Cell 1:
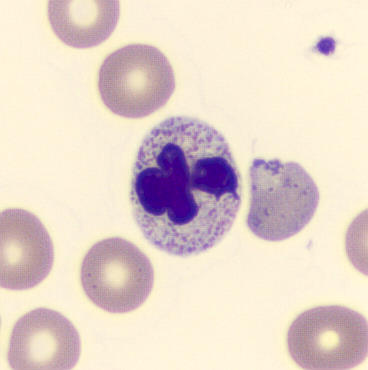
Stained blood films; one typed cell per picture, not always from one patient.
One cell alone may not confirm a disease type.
Neutrophil.
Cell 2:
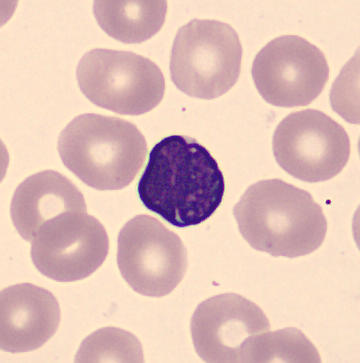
Follicular lymphoma cell.
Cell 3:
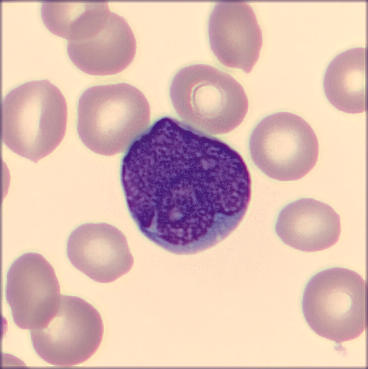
Lymphoblast.
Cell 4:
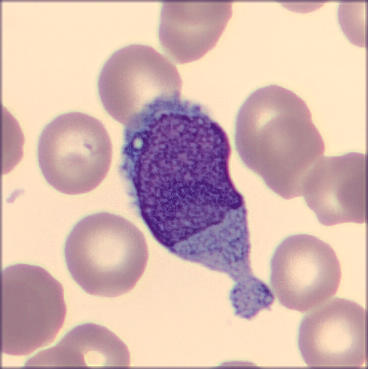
Monocyte.
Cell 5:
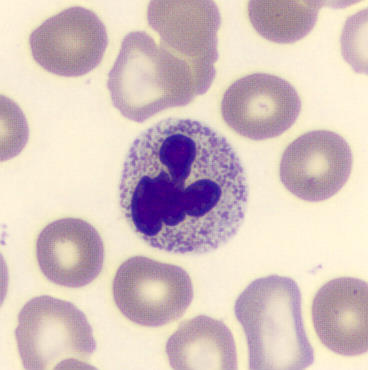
Neutrophil.
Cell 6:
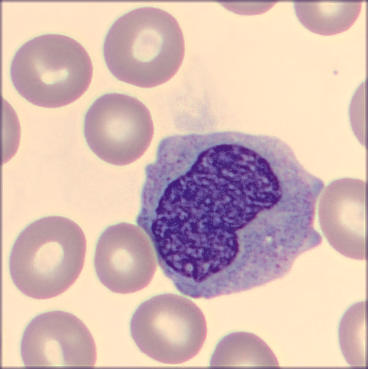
Monocyte.